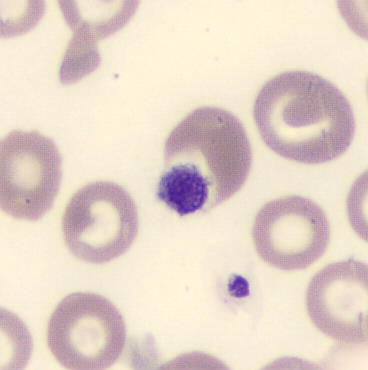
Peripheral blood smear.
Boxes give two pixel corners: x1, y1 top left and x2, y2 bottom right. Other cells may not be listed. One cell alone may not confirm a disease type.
Giant platelet: x1=155 y1=154 x2=227 y2=218